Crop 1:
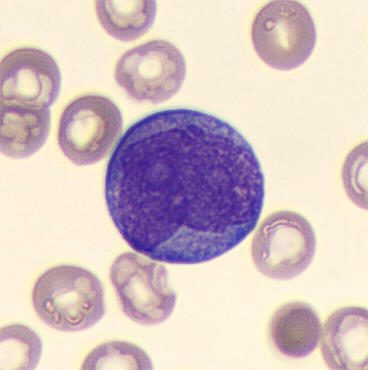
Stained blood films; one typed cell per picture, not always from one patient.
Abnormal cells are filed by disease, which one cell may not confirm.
Acute promyelocytic leukemia (AML-M3) cell.
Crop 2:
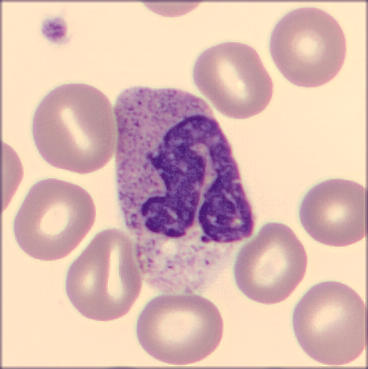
Neutrophil.
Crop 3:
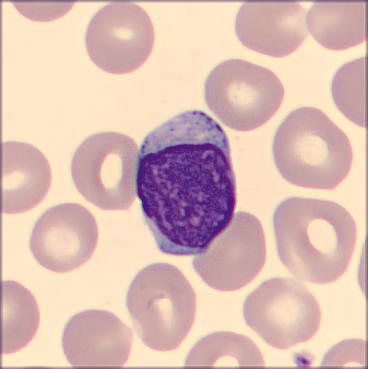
Chronic lymphocytic leukemia cell.